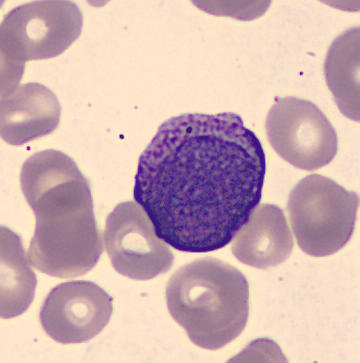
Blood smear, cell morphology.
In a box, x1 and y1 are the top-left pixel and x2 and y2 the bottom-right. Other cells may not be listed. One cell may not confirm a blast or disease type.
Acute promyelocytic leukemia (AML-M3) cell: x1=132 y1=109 x2=267 y2=255